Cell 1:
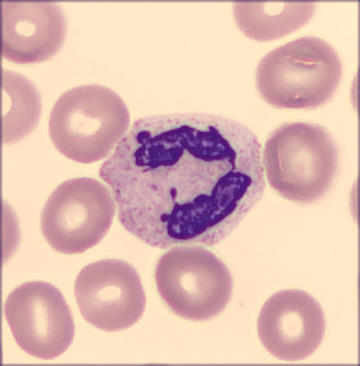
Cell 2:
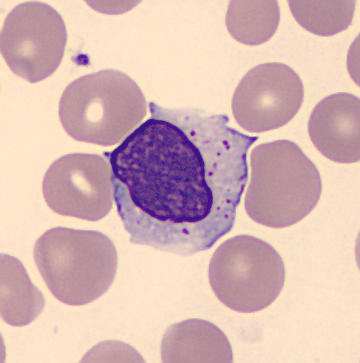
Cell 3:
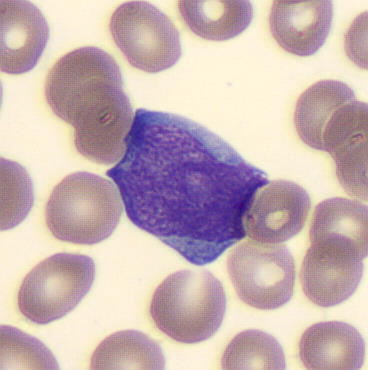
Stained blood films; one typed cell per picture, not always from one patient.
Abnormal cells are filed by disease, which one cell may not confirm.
Cell 1: neutrophil
Cell 2: large granular lymphocyte
Cell 3: myeloblast